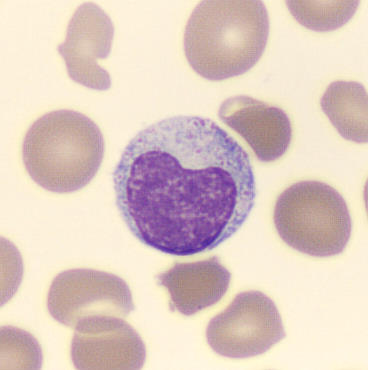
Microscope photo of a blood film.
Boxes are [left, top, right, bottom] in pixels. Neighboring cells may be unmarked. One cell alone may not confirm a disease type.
Large granular lymphocyte: [111, 113, 259, 261]